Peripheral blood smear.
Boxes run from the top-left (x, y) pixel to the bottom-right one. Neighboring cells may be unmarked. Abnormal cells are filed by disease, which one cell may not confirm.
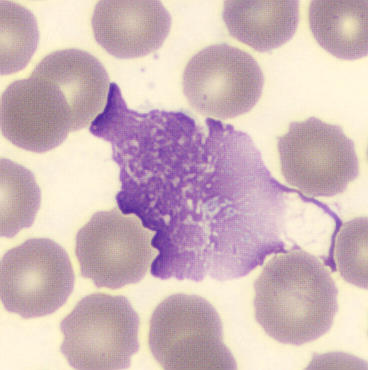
Lysed cell: (104, 104) to (286, 284)